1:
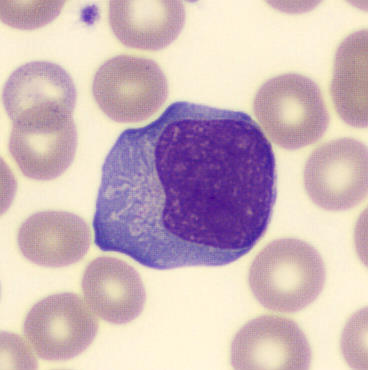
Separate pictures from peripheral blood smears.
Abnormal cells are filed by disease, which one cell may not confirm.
Hyperbasophilic/activated lymphocyte.
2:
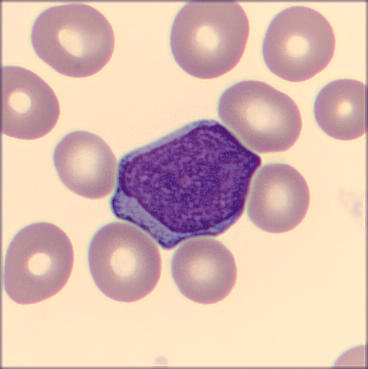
Undifferentiated blast.